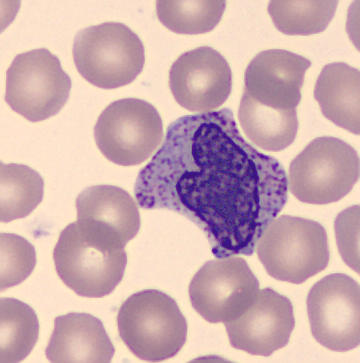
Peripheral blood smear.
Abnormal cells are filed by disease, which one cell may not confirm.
Metamyelocyte.